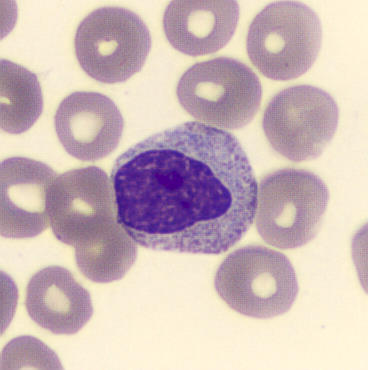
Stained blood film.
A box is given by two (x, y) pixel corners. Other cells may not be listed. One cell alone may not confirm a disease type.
(108, 118)-(260, 257): myelocyte